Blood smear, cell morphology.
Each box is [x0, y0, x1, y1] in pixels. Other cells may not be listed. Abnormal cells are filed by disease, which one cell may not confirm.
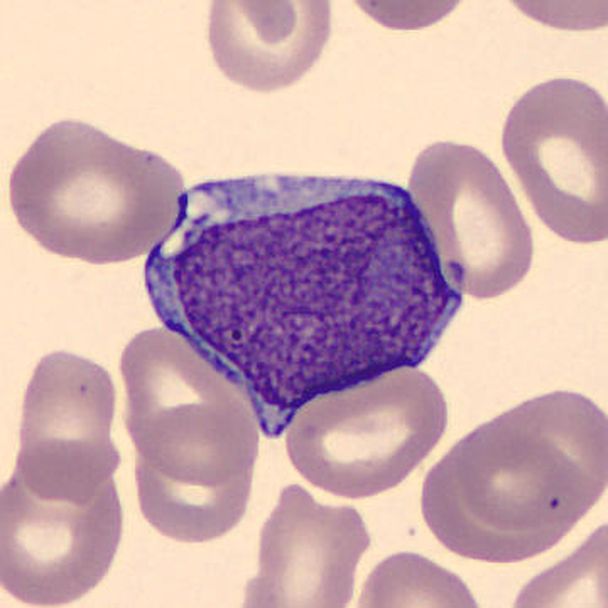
[144, 166, 457, 437]: myeloblast